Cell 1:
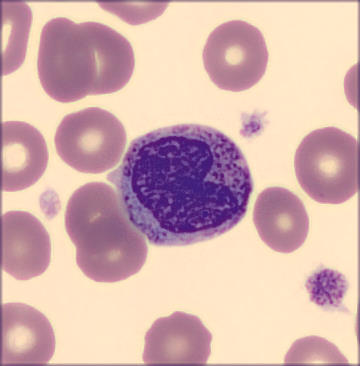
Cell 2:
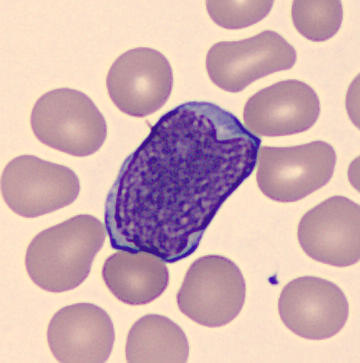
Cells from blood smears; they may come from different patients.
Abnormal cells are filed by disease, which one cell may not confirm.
Cell 1: metamyelocyte
Cell 2: lymphoblast